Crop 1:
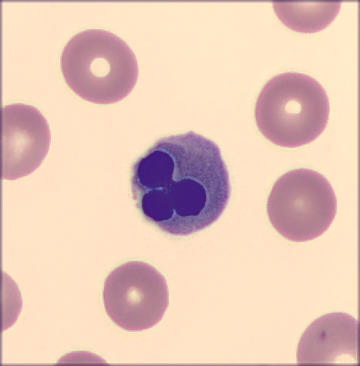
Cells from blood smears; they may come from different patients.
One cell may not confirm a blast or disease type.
Erythroblast.
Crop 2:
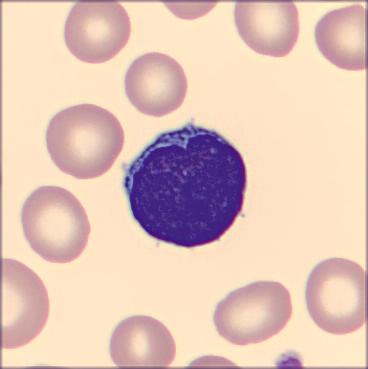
Lymphocyte.
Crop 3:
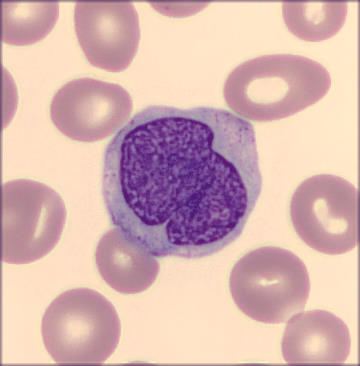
Monocyte.